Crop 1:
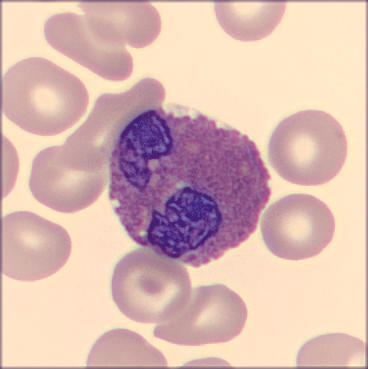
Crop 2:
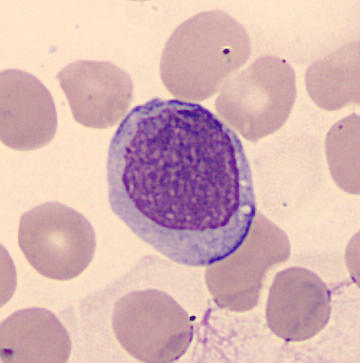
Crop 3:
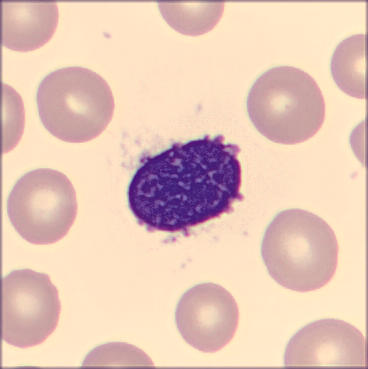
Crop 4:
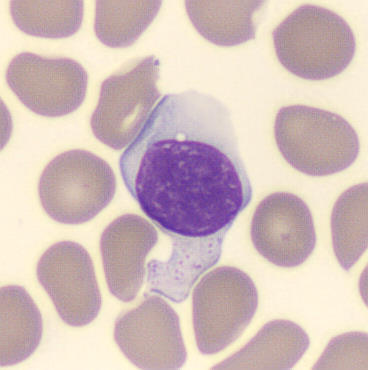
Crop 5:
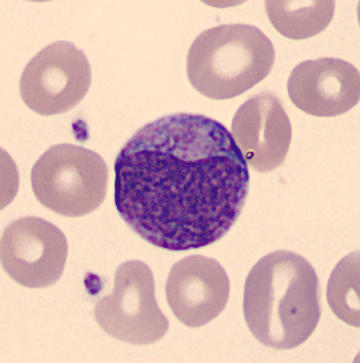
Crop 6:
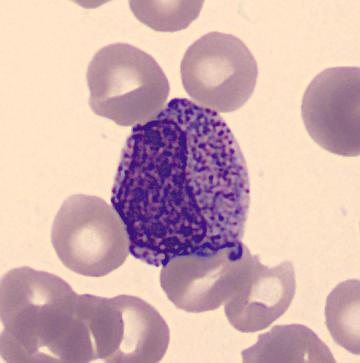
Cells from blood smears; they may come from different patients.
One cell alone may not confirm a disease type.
Crop 1: eosinophil
Crop 2: mantle cell lymphoma cell
Crop 3: chronic lymphocytic leukemia cell
Crop 4: large granular lymphocyte
Crop 5: myelocyte
Crop 6: myelocyte